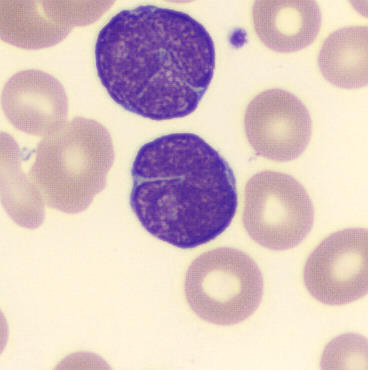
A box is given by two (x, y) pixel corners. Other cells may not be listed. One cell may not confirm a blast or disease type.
Peripheral blood smear.
(93, 3)-(218, 123): mantle cell lymphoma cell
(127, 129)-(240, 250): mantle cell lymphoma cell